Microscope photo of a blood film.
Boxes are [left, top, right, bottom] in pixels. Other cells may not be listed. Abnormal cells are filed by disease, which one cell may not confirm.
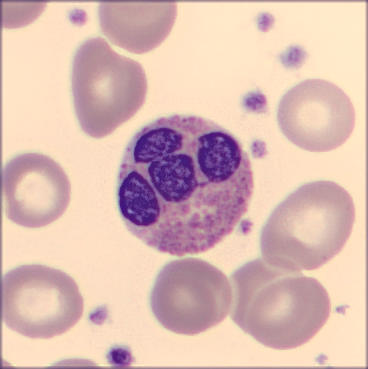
Eosinophil: [114, 111, 255, 259]